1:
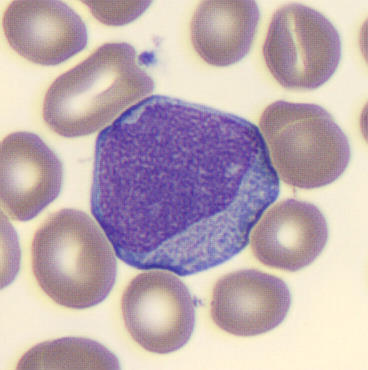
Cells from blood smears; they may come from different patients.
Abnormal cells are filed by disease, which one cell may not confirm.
Monoblast.
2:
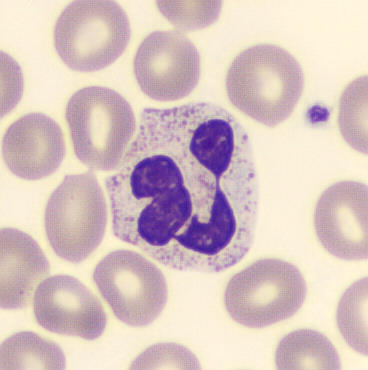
Neutrophil.
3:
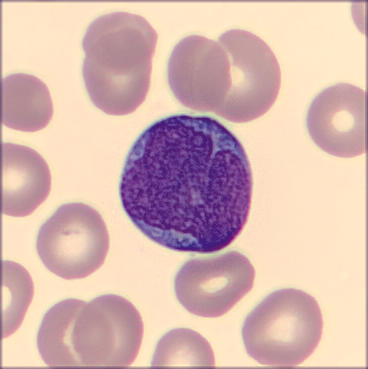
Myeloblast.
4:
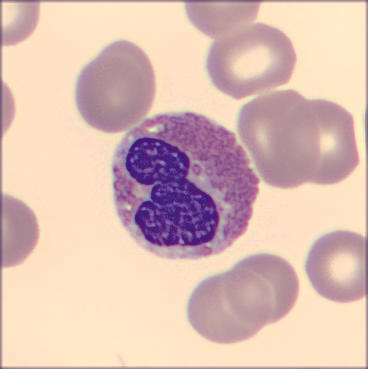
Eosinophil.